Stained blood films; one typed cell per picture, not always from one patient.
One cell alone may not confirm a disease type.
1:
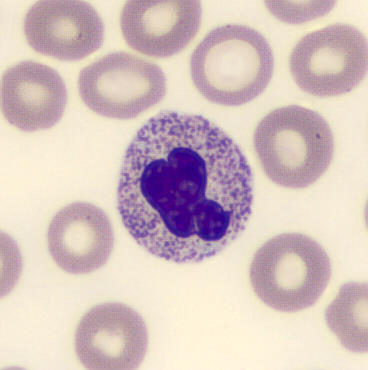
Neutrophil.
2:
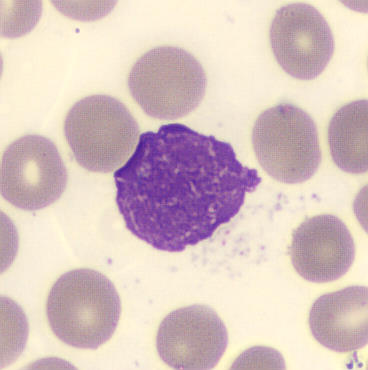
Lysed cell.
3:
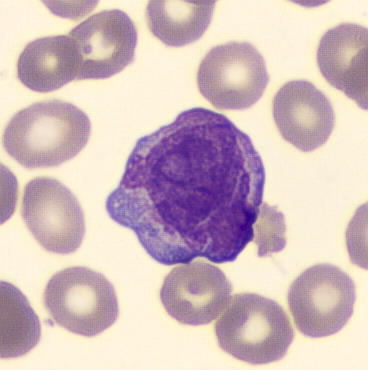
Acute promyelocytic leukemia (AML-M3) cell.